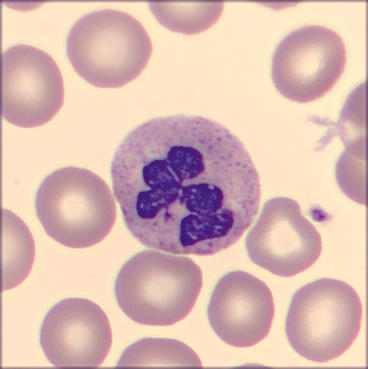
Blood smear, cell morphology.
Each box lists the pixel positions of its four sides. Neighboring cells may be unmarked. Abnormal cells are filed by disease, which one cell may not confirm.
Neutrophil: left=109, top=114, right=261, bottom=259